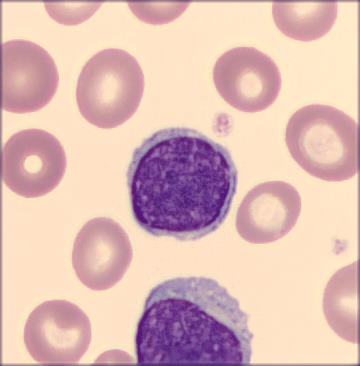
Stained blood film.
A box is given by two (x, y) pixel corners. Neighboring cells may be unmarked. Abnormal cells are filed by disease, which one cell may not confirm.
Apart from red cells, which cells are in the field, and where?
Chronic lymphocytic leukemia cell: (124, 124)-(238, 241)
Chronic lymphocytic leukemia cell: (133, 273)-(253, 366)